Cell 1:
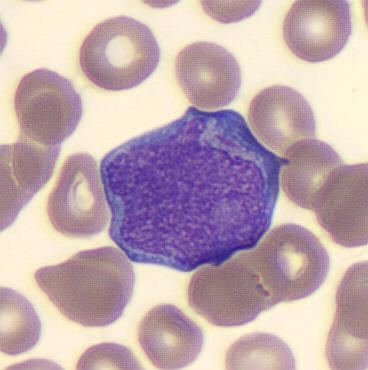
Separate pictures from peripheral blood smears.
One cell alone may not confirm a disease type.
Myeloblast.
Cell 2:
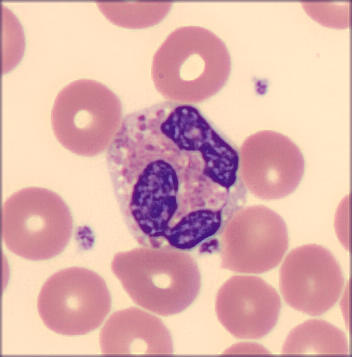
Eosinophil.